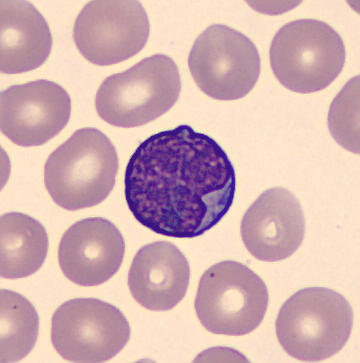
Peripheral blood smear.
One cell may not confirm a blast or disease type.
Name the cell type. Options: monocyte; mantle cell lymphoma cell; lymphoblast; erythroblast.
Lymphoblast.